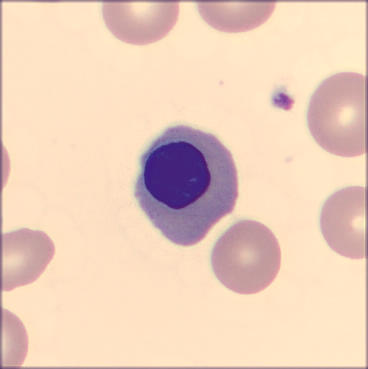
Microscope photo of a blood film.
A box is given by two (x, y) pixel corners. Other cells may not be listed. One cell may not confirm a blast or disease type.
Erythroblast: (134, 122)-(238, 245)